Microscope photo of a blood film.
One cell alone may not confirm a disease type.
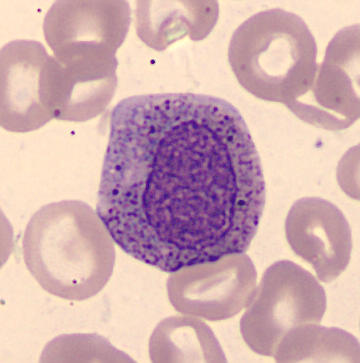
This is a myelocyte.